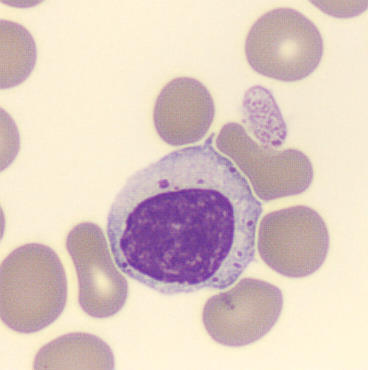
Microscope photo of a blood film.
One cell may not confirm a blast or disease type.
The cell is a large granular lymphocyte.